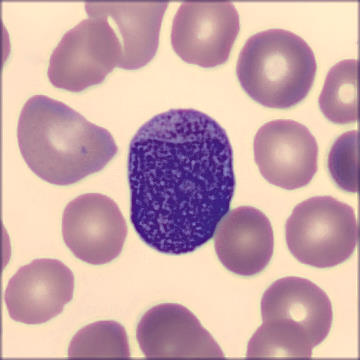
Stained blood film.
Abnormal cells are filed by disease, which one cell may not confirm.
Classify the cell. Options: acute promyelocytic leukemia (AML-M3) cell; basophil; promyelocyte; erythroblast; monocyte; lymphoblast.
Acute promyelocytic leukemia (AML-M3) cell.